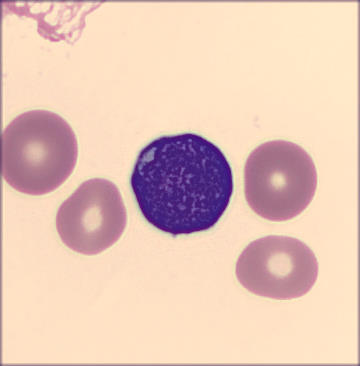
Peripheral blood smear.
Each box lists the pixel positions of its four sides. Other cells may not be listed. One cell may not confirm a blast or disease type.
Lymphoblast: left=128, top=130, right=234, bottom=237